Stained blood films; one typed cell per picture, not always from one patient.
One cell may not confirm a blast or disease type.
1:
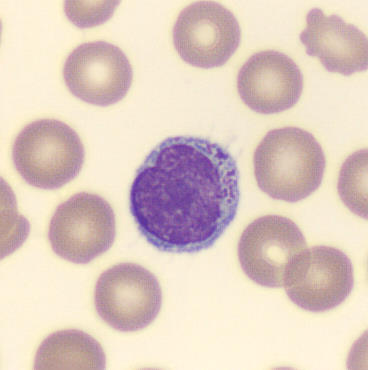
Large granular lymphocyte.
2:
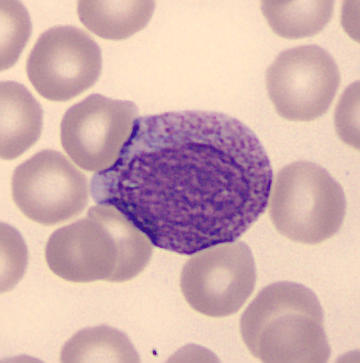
Myelocyte.
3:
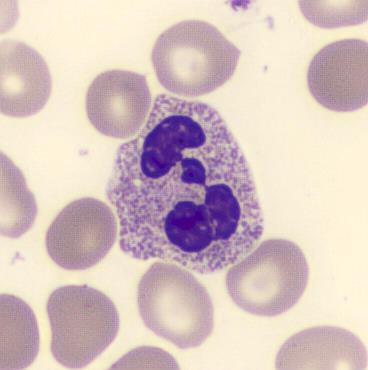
Neutrophil.
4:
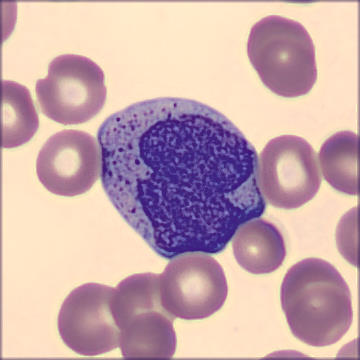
Acute promyelocytic leukemia (AML-M3) cell.
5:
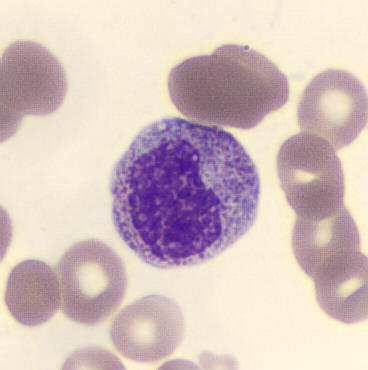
Myelocyte.
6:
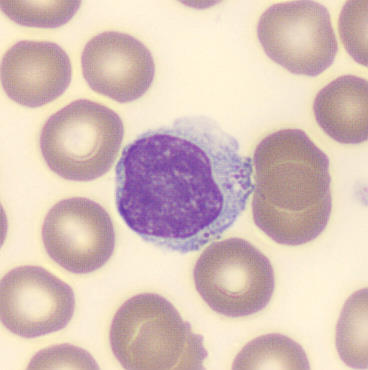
Large granular lymphocyte.